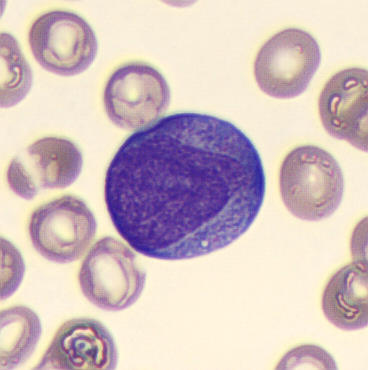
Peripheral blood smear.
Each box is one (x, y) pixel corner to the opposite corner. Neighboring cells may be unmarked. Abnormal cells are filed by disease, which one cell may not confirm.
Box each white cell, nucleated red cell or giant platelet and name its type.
Acute promyelocytic leukemia (AML-M3) cell: (100, 105) to (271, 262)